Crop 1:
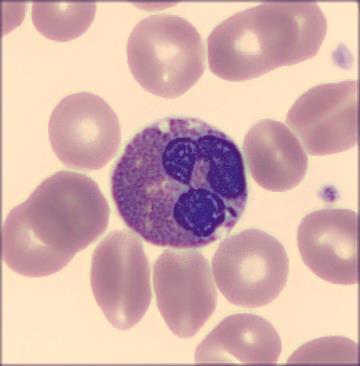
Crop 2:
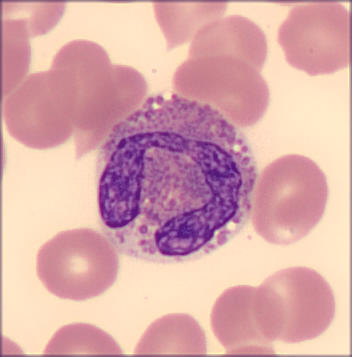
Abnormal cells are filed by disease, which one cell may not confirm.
Cells from blood smears; they may come from different patients.
Crop 1: eosinophil
Crop 2: eosinophil